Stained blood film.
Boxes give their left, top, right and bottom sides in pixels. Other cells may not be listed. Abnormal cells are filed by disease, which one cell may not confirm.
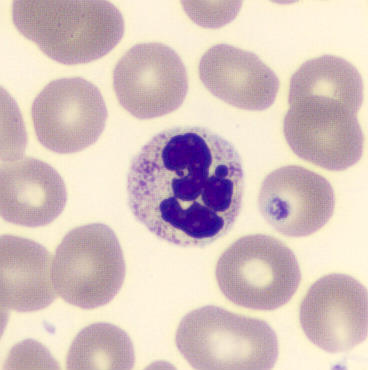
Neutrophil: left=125, top=124, right=246, bottom=249